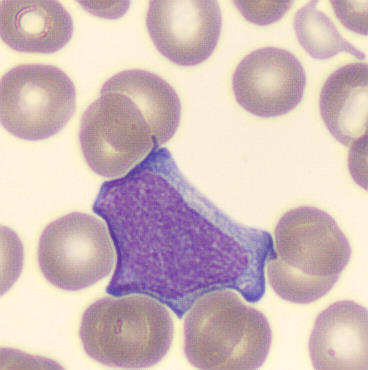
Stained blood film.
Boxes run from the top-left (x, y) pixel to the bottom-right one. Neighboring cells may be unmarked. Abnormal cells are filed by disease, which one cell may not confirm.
(91, 143) to (272, 317): undifferentiated blast